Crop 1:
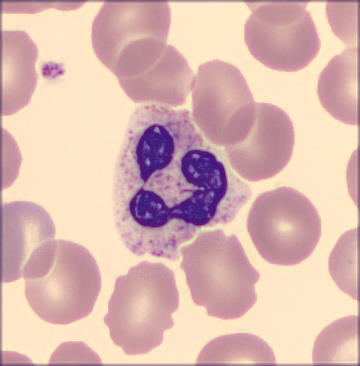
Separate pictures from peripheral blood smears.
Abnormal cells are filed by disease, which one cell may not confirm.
Neutrophil.
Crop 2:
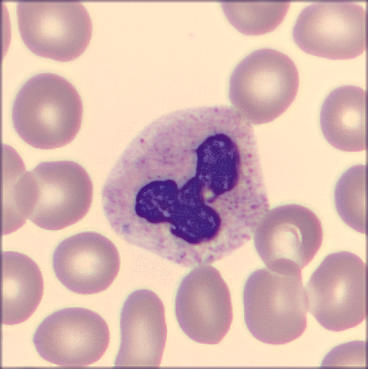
Neutrophil.